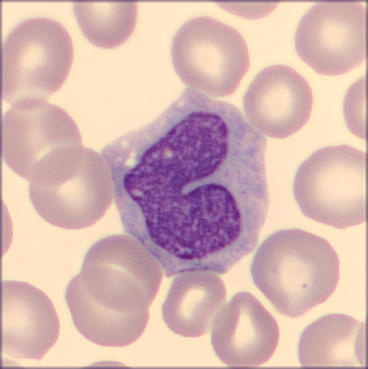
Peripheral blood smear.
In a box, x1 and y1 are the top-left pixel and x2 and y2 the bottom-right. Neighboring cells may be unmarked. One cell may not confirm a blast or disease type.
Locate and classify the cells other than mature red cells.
Monocyte: x1=104 y1=88 x2=271 y2=278